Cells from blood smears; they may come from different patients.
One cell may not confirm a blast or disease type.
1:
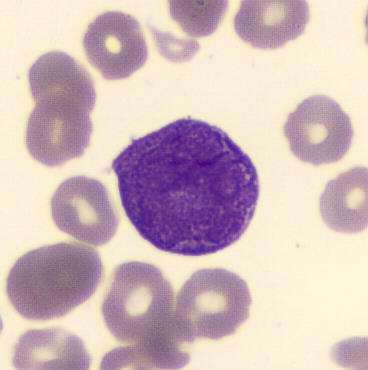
Acute promyelocytic leukemia (AML-M3) cell.
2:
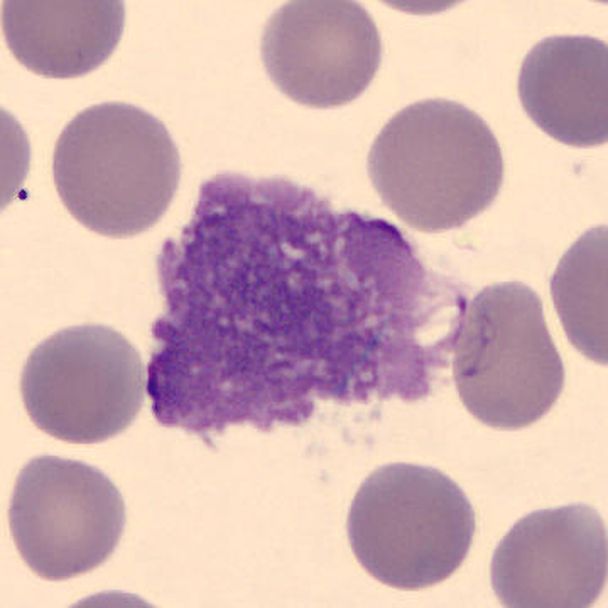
Lysed cell.
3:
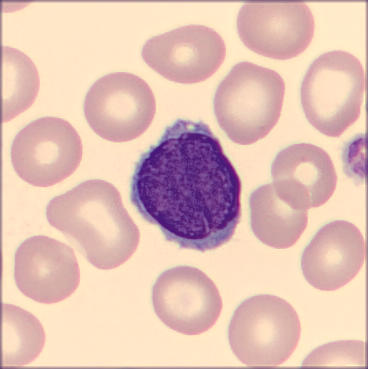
Sézary cell.